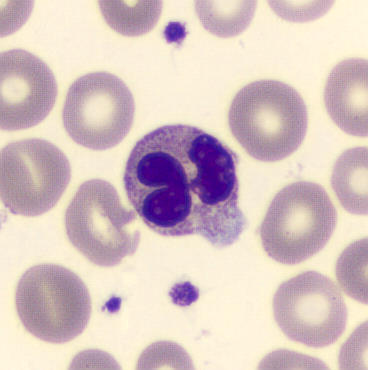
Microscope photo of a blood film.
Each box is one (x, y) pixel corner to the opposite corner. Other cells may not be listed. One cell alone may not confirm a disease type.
Neutrophil: (122, 120) to (245, 244)